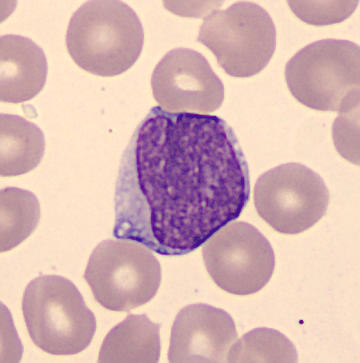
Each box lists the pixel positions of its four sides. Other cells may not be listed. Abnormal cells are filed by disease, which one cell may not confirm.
Blood smear, cell morphology.
Mantle cell lymphoma cell: left=111, top=103, right=250, bottom=256